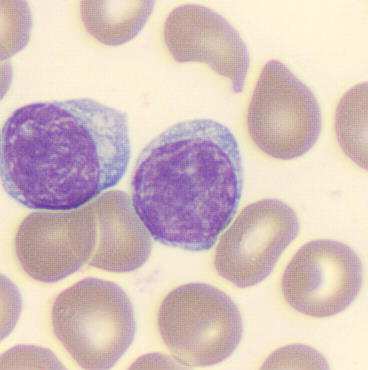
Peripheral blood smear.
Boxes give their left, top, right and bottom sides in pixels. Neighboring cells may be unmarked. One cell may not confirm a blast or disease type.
Chronic lymphocytic leukemia cell: left=1, top=95, right=130, bottom=213
Chronic lymphocytic leukemia cell: left=128, top=117, right=247, bottom=252